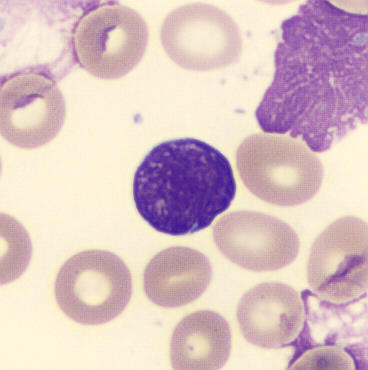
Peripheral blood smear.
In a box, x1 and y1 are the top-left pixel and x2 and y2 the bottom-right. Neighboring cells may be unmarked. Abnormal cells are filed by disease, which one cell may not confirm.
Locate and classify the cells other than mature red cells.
Mantle cell lymphoma cell: x1=128 y1=135 x2=237 y2=238
Lysed cell: x1=248 y1=3 x2=364 y2=160
Lysed cell: x1=282 y1=253 x2=368 y2=370
3 cells are marked: lysed cell (2) and mantle cell lymphoma cell (1).